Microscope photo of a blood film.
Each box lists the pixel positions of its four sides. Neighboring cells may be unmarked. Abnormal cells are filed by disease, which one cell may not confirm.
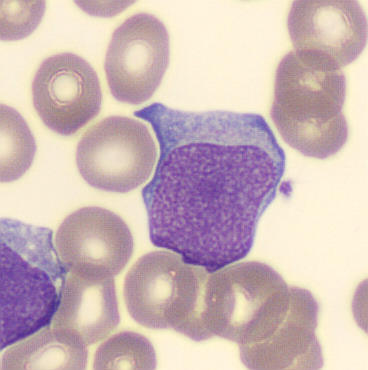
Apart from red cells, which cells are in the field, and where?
Undifferentiated blast: left=0, top=210, right=66, bottom=360
Undifferentiated blast: left=138, top=103, right=288, bottom=273